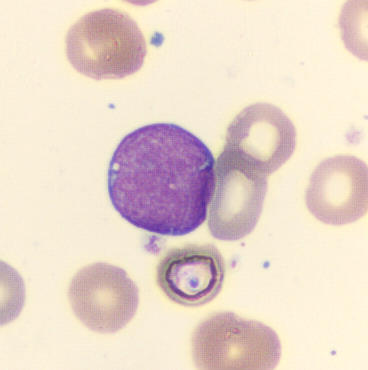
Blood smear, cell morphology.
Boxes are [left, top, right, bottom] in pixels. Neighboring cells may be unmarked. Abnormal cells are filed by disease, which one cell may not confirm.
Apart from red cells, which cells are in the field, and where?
Lymphoblast: [105, 118, 218, 238]